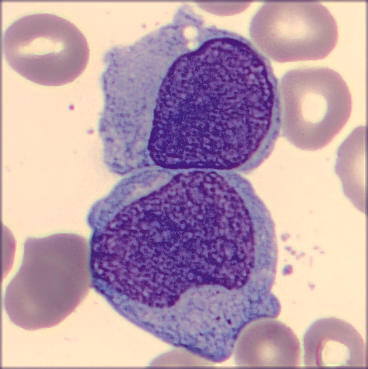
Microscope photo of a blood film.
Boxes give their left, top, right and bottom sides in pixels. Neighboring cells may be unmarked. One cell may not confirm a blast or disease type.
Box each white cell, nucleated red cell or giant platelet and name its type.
Monoblast: left=85, top=164, right=277, bottom=364
Monoblast: left=96, top=5, right=284, bottom=189